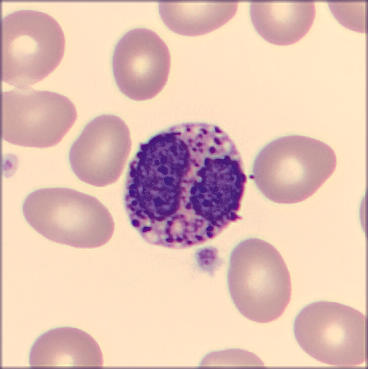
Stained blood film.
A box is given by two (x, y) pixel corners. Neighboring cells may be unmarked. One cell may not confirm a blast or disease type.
Basophil: (121, 120)-(247, 250)